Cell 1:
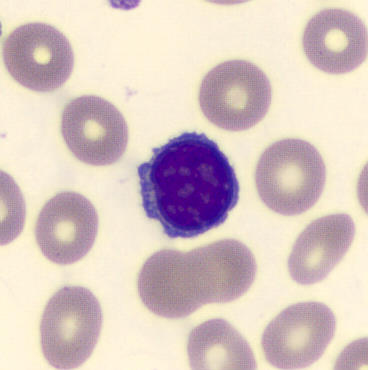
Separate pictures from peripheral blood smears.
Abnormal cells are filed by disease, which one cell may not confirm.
Lymphocyte.
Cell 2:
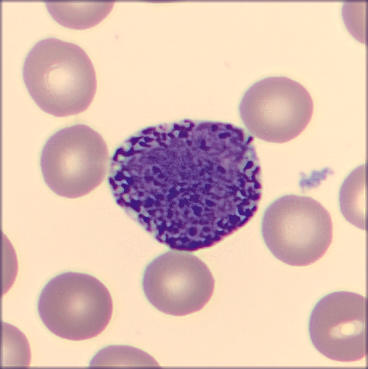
Basophil.
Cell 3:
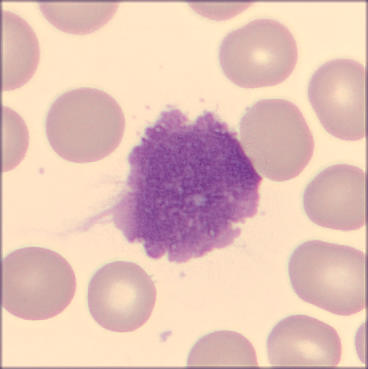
Lysed cell.